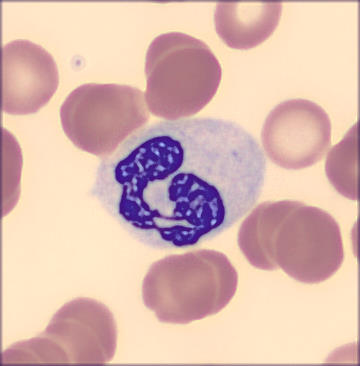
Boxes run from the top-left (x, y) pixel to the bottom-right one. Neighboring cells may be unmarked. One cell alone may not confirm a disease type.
Blood smear, cell morphology.
Neutrophil: (92, 117) to (263, 253)